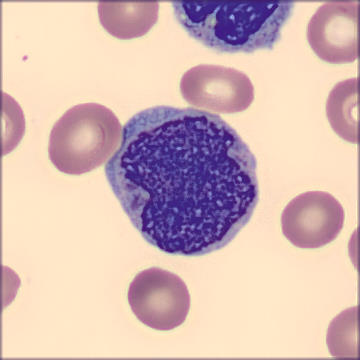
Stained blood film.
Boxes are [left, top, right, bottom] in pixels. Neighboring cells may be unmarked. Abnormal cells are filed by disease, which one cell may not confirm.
[104, 104, 261, 257]: acute promyelocytic leukemia (AML-M3) cell